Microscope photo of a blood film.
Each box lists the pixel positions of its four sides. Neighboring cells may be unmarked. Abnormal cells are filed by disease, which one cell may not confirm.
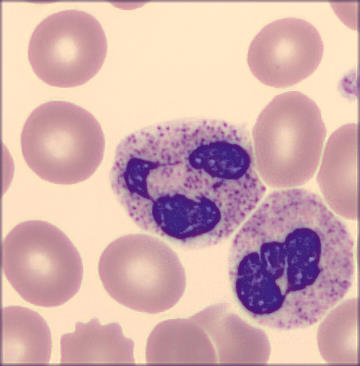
left=108, top=115, right=263, bottom=249: neutrophil
left=227, top=189, right=355, bottom=330: neutrophil